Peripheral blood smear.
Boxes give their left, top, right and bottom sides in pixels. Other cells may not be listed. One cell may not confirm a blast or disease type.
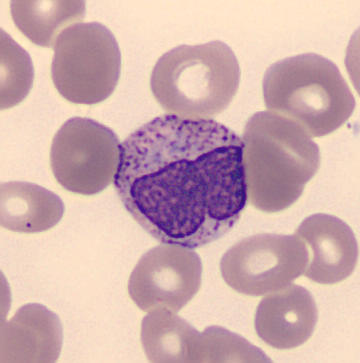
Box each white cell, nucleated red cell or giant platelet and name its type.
Metamyelocyte: left=112, top=111, right=250, bottom=250